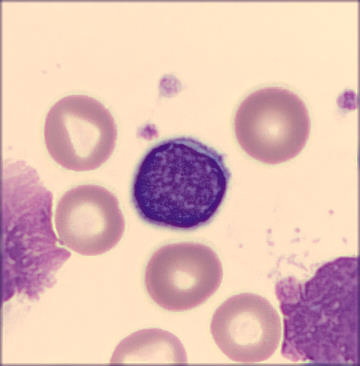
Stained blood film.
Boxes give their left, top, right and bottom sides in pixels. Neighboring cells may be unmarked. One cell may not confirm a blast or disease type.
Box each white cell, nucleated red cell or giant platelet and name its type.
Chronic lymphocytic leukemia cell: left=129, top=134, right=231, bottom=231